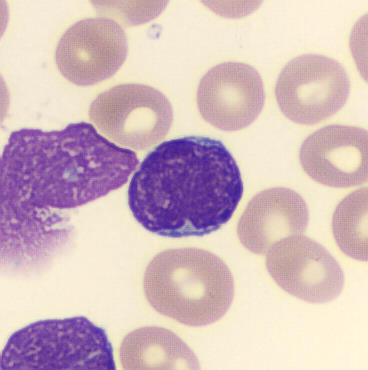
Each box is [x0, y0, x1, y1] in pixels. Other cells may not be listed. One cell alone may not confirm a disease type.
Blood smear, cell morphology.
[0, 111, 120, 231]: lysed cell
[127, 134, 244, 241]: mantle cell lymphoma cell